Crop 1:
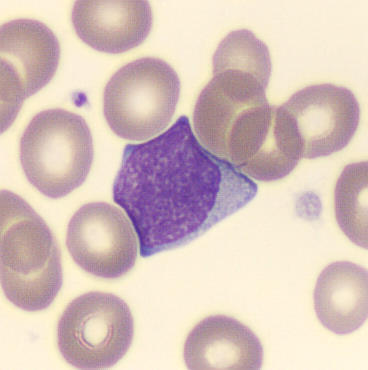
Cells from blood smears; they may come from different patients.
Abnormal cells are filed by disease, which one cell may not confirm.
Undifferentiated blast.
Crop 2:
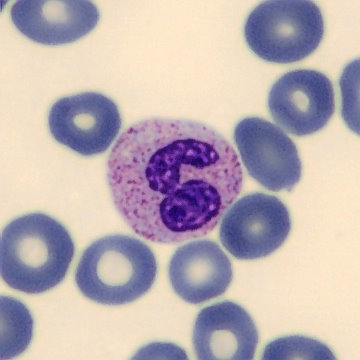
Neutrophil.
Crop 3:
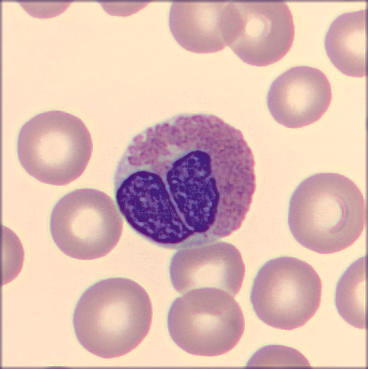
Eosinophil.
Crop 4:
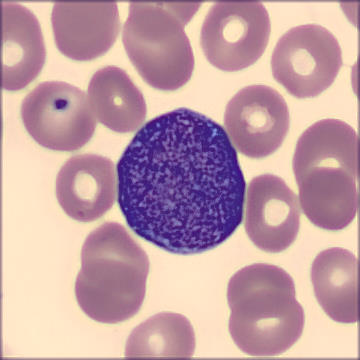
Acute promyelocytic leukemia (AML-M3) cell.
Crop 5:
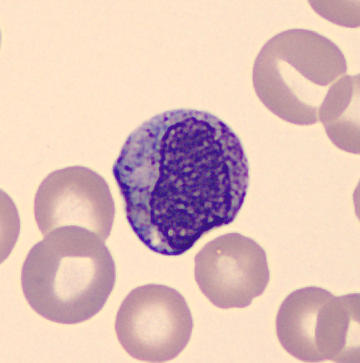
Myelocyte.
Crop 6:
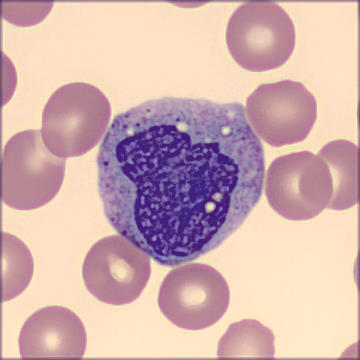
Monocyte.
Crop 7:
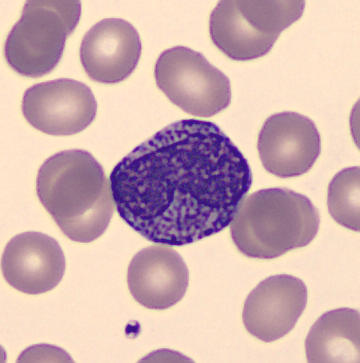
Metamyelocyte.
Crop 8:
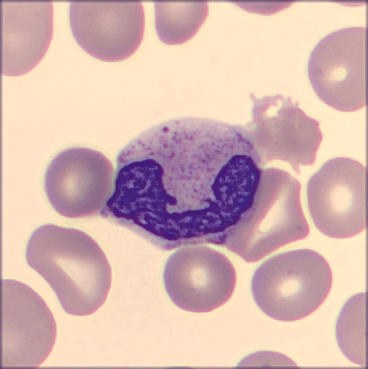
Neutrophil.